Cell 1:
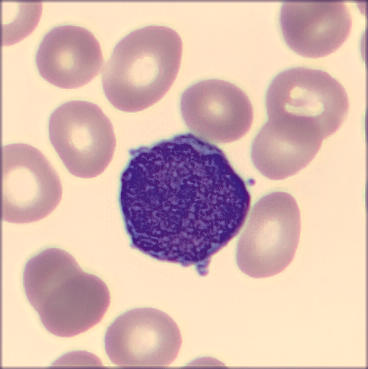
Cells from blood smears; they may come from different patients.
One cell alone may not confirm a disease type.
Acute promyelocytic leukemia (AML-M3) cell.
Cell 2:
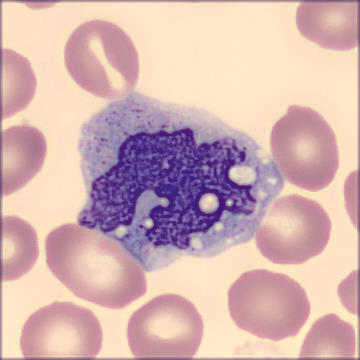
Monocyte.
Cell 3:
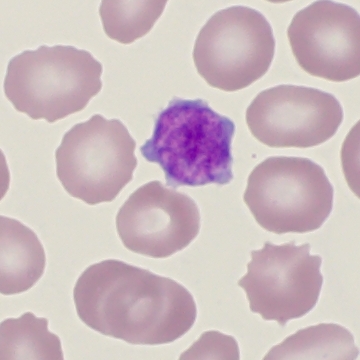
Giant platelet.